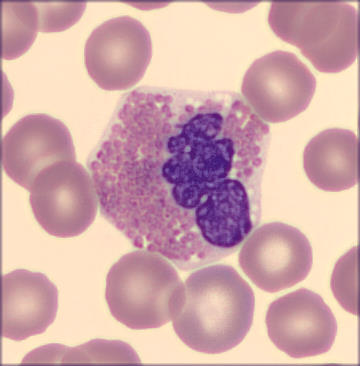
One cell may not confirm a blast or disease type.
Peripheral blood smear.
Eosinophil.